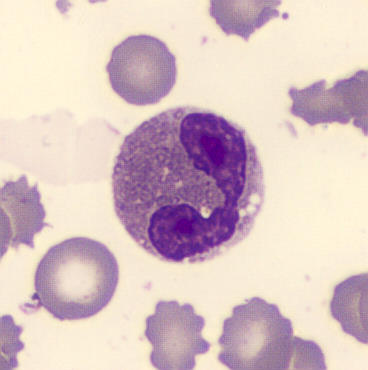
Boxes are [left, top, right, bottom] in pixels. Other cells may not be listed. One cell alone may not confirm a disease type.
Stained blood film.
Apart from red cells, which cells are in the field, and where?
Eosinophil: [109, 105, 268, 267]